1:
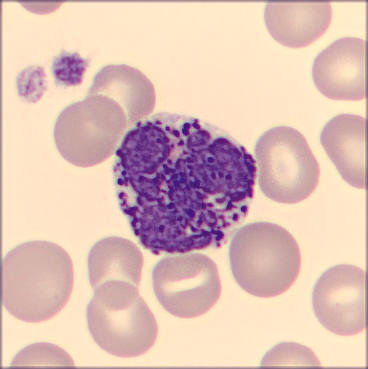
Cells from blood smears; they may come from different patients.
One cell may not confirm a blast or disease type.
Basophil.
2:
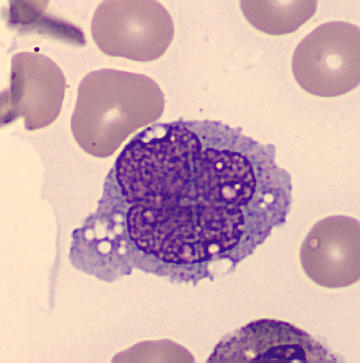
Monoblast.
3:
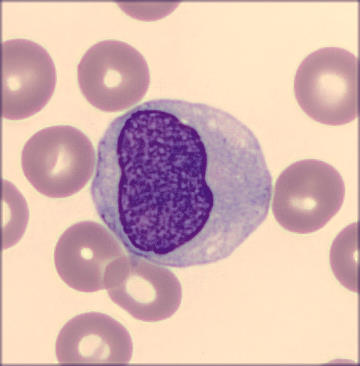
Monocyte.